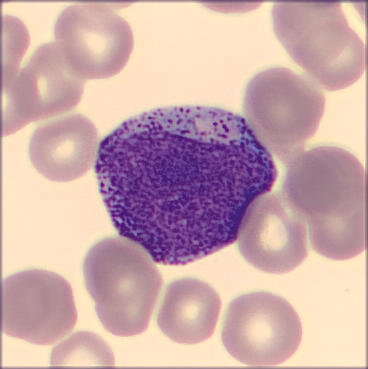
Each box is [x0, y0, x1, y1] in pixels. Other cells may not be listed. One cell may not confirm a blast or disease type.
Peripheral blood smear.
[92, 102, 277, 266]: myeloblast